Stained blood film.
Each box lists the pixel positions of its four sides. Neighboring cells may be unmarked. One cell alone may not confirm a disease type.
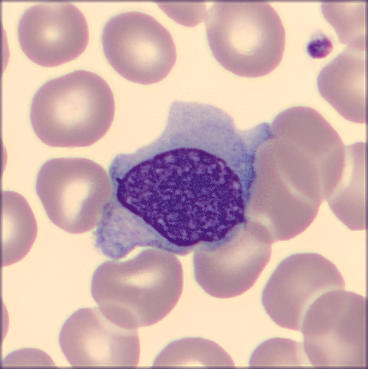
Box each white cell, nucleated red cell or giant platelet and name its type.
Hyperbasophilic/activated lymphocyte: left=95, top=101, right=256, bottom=260